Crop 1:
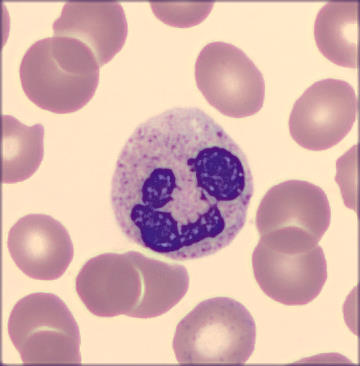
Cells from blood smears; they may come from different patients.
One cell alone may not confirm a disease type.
Neutrophil.
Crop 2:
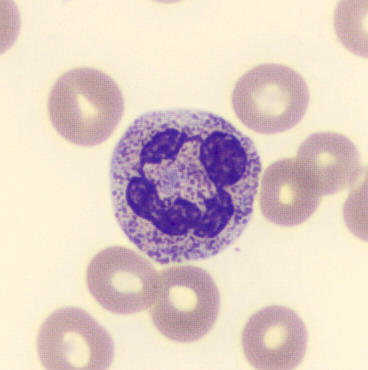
Neutrophil.